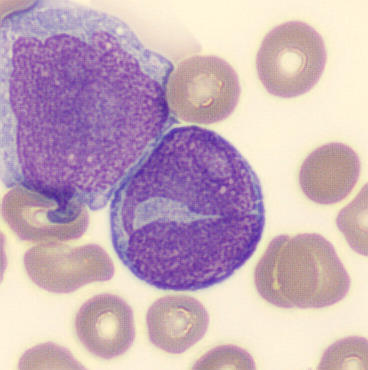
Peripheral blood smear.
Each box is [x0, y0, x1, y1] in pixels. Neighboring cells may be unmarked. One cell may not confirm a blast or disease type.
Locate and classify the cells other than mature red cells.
Myeloblast: [2, 0, 174, 216]
Myeloblast: [105, 122, 270, 295]